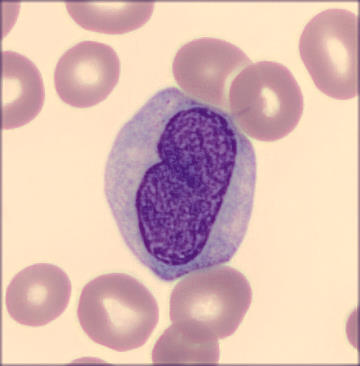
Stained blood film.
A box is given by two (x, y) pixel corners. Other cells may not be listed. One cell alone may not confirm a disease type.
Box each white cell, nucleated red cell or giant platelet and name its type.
Monocyte: (101, 84)-(255, 285)